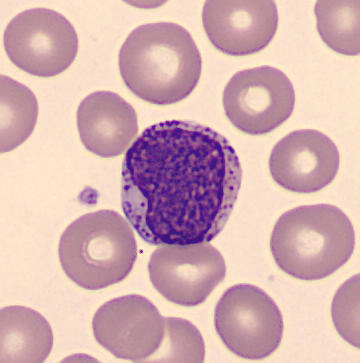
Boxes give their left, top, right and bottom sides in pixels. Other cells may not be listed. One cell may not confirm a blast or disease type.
Stained blood film.
left=119, top=118, right=244, bottom=247: myelocyte